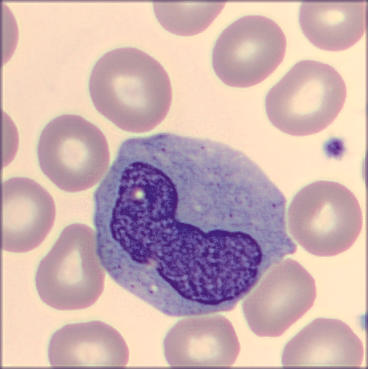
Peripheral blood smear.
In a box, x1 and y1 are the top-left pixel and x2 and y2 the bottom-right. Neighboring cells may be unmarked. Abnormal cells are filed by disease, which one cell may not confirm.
x1=90 y1=128 x2=292 y2=318: monocyte